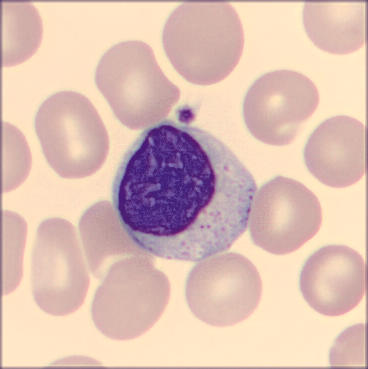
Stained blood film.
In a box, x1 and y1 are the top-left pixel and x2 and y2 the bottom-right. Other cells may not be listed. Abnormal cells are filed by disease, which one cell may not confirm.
Large granular lymphocyte: x1=109 y1=119 x2=255 y2=263